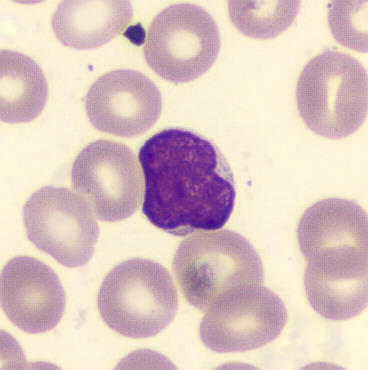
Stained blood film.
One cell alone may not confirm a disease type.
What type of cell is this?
The cell is a mantle cell lymphoma cell.